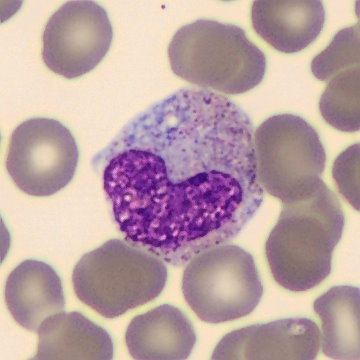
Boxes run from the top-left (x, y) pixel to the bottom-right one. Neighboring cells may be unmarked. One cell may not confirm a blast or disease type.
Stained blood film.
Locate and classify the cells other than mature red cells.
Metamyelocyte: (92, 84) to (268, 267)